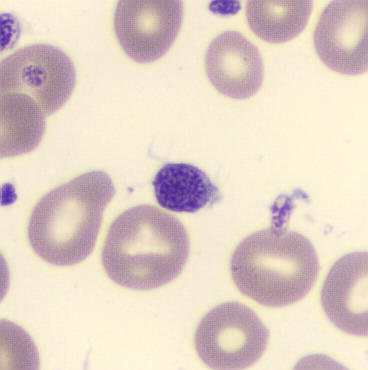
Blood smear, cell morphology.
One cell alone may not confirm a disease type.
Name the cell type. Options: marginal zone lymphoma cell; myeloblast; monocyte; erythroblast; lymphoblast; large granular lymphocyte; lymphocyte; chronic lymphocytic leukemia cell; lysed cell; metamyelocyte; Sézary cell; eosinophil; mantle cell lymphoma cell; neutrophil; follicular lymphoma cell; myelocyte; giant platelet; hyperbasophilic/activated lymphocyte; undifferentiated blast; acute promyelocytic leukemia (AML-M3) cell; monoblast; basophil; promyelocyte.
Giant platelet.